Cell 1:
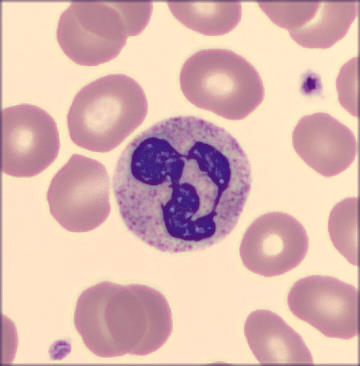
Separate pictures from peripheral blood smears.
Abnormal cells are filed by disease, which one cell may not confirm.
Neutrophil.
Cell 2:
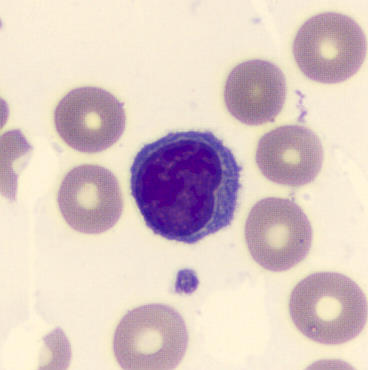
Lymphocyte.
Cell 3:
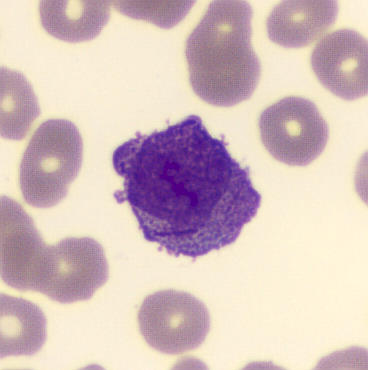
Acute promyelocytic leukemia (AML-M3) cell.